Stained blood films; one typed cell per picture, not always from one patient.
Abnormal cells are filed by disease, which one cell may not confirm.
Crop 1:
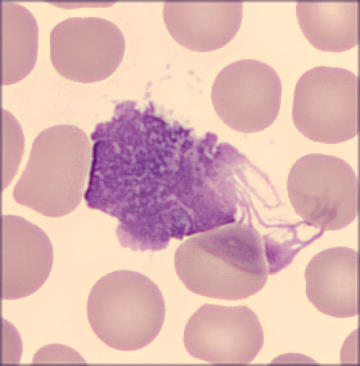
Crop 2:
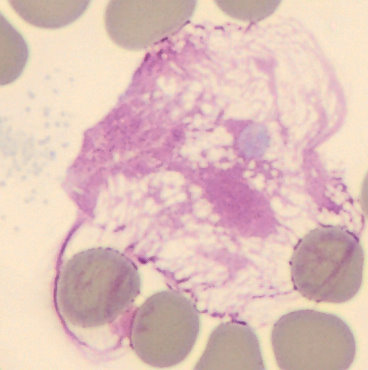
Crop 1: lysed cell
Crop 2: lysed cell